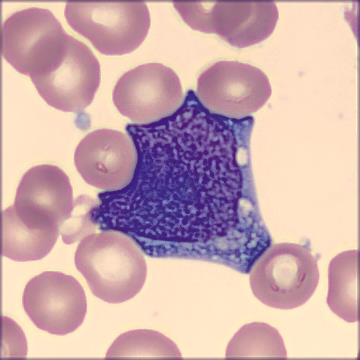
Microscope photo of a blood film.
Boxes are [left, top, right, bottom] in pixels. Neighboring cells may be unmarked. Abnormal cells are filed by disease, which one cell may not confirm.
Lymphoblast: [92, 89, 271, 277]